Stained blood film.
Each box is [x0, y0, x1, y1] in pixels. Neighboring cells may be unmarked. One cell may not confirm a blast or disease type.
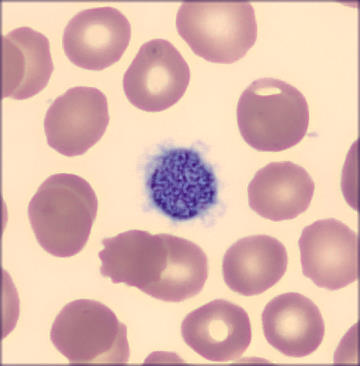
[138, 138, 221, 222]: giant platelet